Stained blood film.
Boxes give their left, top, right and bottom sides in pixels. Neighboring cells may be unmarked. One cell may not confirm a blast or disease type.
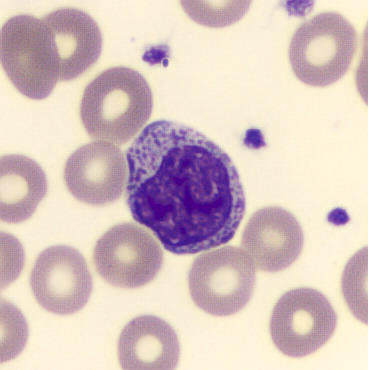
left=123, top=119, right=247, bottom=256: myelocyte